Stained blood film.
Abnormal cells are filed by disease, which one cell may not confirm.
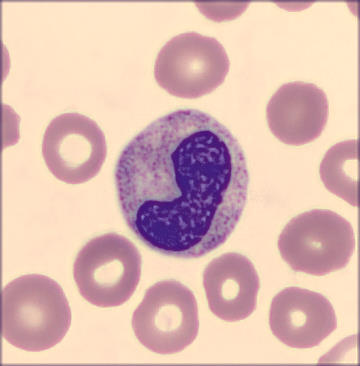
The cell is a metamyelocyte.